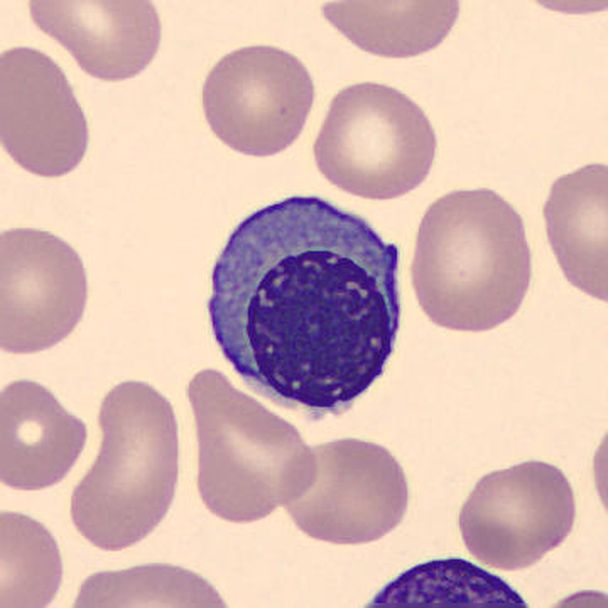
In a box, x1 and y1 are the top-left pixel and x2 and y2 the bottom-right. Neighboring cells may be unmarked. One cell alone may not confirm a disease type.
Peripheral blood smear.
Erythroblast: x1=207 y1=194 x2=405 y2=419